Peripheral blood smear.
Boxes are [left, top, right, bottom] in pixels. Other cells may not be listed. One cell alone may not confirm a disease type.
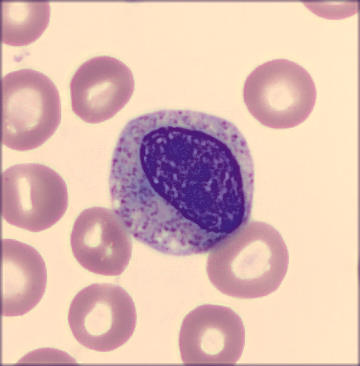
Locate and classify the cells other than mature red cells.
Myelocyte: [107, 104, 255, 256]